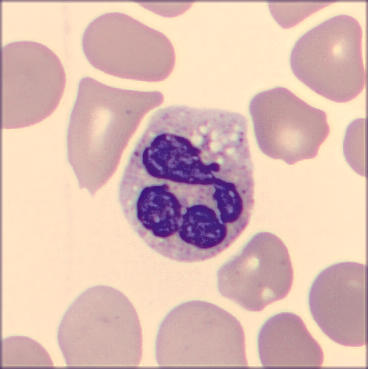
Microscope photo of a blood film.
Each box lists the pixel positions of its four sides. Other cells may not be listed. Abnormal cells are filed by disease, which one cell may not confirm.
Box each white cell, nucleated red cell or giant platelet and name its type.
Neutrophil: left=118, top=104, right=258, bottom=264